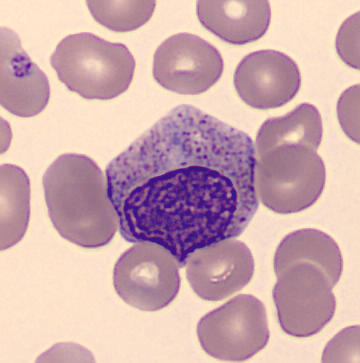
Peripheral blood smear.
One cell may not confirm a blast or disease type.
Myelocyte.